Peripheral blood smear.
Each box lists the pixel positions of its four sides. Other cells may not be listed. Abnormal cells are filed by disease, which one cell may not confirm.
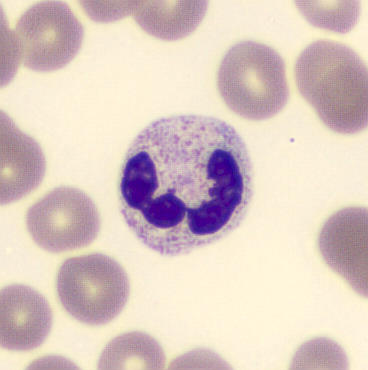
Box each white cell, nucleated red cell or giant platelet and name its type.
Neutrophil: left=115, top=111, right=257, bottom=259